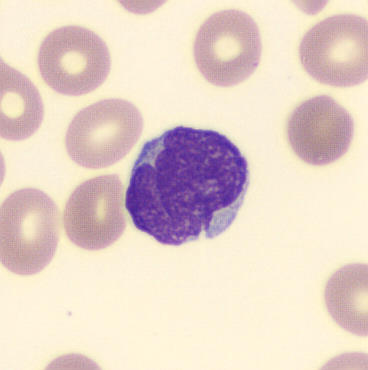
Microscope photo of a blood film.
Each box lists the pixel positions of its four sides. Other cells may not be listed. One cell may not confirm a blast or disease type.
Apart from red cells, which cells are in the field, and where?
Mantle cell lymphoma cell: left=124, top=121, right=252, bottom=248